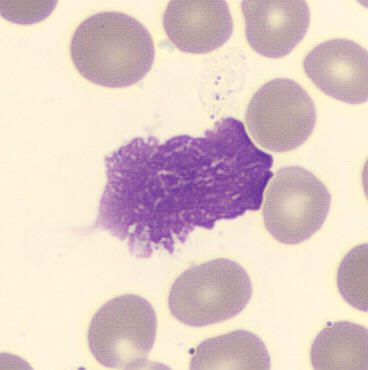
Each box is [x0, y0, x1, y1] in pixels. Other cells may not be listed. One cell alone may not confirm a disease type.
Microscope photo of a blood film.
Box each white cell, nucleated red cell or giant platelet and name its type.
Lysed cell: [92, 118, 275, 262]